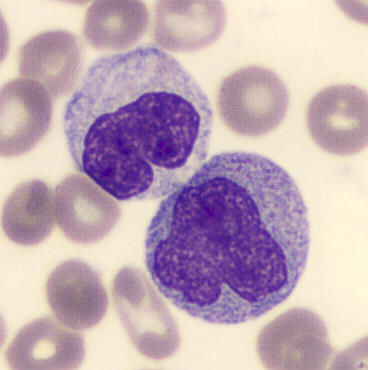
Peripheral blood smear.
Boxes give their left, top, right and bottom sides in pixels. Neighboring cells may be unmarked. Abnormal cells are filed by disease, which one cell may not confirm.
left=64, top=37, right=195, bottom=177: monocyte
left=143, top=152, right=314, bottom=324: monocyte